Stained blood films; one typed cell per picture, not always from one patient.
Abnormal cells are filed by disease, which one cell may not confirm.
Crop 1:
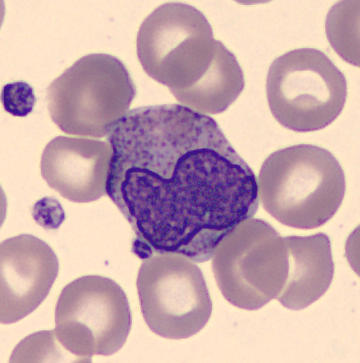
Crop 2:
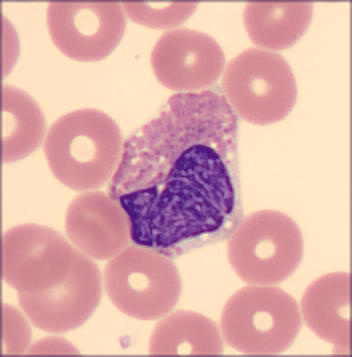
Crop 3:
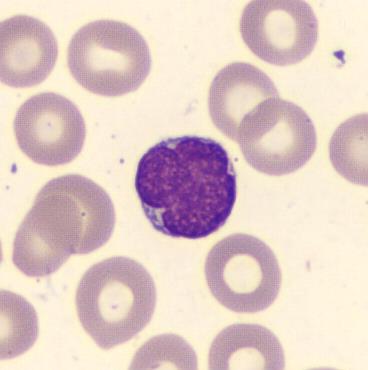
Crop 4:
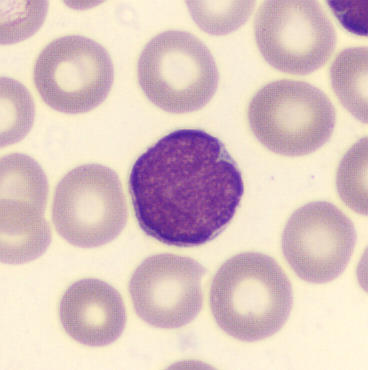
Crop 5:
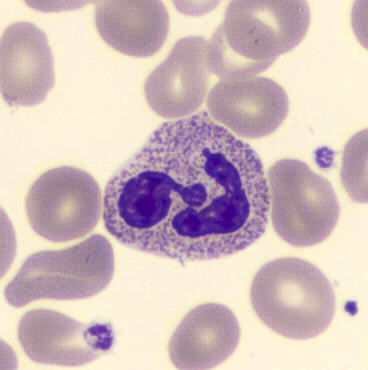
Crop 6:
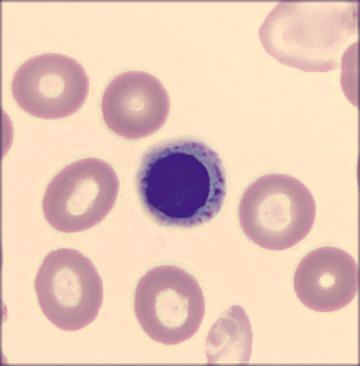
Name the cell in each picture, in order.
Crop 1: metamyelocyte
Crop 2: eosinophil
Crop 3: mantle cell lymphoma cell
Crop 4: mantle cell lymphoma cell
Crop 5: neutrophil
Crop 6: erythroblast